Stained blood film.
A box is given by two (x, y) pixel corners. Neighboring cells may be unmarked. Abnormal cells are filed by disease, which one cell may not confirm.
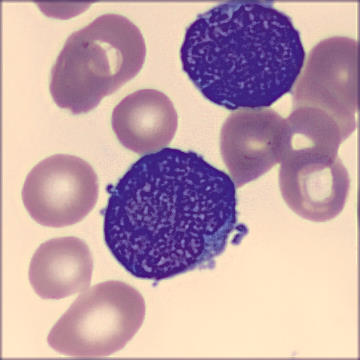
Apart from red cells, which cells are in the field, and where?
Undifferentiated blast: (99, 144)-(240, 282)
Undifferentiated blast: (178, 0)-(307, 111)